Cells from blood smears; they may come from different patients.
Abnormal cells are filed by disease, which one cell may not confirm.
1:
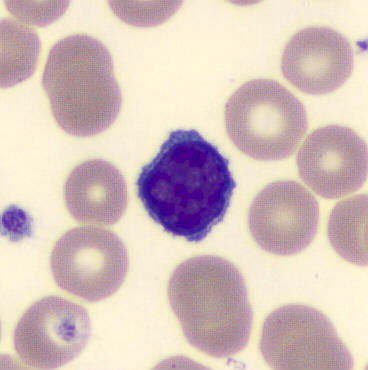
Lymphocyte.
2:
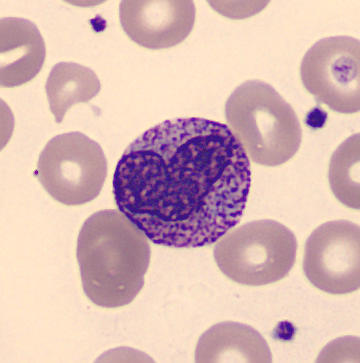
Metamyelocyte.
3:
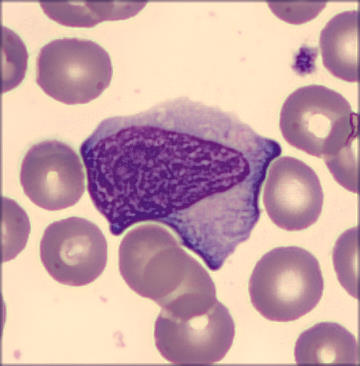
Hyperbasophilic/activated lymphocyte.
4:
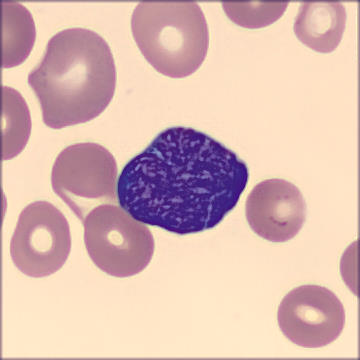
Lymphoblast.
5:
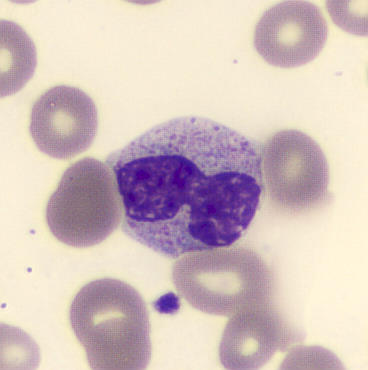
Metamyelocyte.
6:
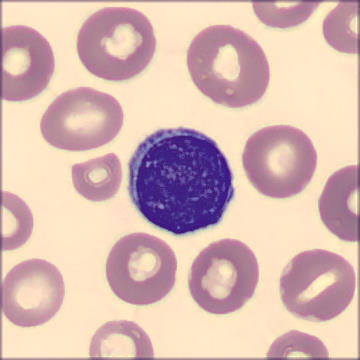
Lymphocyte.